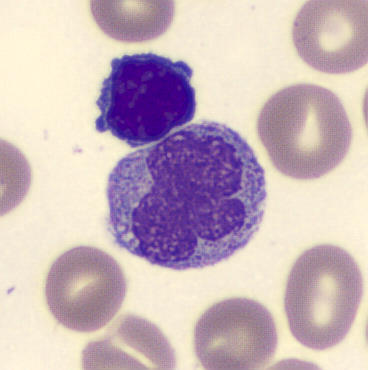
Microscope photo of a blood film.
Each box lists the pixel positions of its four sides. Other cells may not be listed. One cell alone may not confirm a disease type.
Monocyte: left=103, top=118, right=270, bottom=272